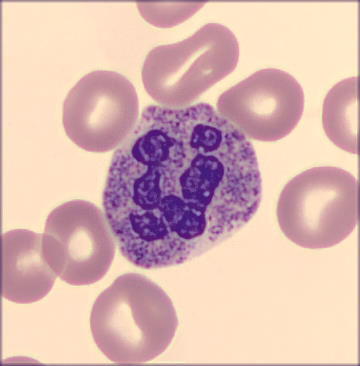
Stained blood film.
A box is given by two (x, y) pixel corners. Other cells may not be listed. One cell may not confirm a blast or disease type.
Neutrophil: (99, 101)-(262, 270)